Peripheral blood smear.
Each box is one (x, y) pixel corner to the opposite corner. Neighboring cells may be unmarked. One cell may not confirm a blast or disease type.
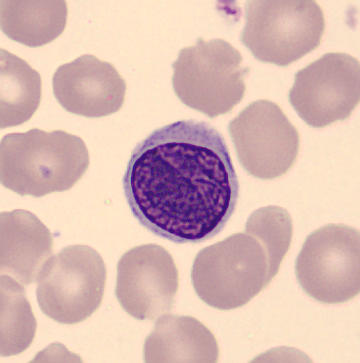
Sézary cell: (122, 119) to (239, 244)